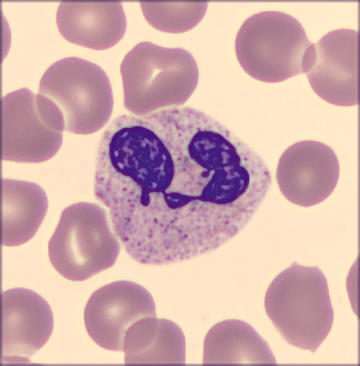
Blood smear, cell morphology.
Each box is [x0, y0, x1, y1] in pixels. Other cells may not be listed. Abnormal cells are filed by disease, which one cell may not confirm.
[90, 102, 272, 267]: neutrophil